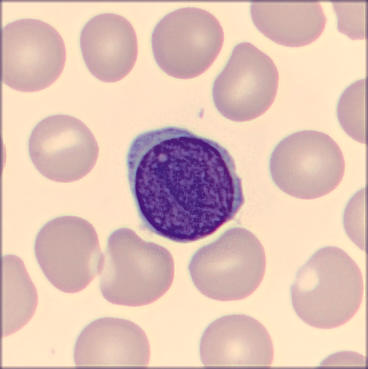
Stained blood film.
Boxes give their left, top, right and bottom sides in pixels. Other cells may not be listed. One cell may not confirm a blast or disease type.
Sézary cell: left=126, top=124, right=243, bottom=242